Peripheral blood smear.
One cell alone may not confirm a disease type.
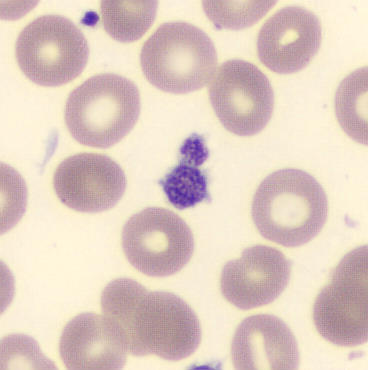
The cell is a giant platelet.